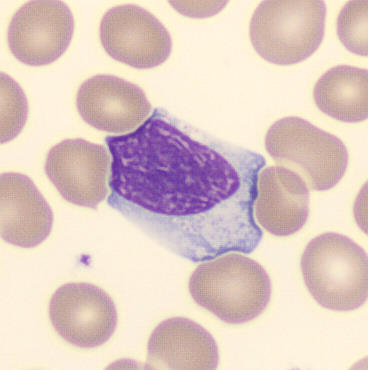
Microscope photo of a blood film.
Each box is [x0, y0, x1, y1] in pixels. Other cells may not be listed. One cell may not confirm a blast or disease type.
Hyperbasophilic/activated lymphocyte: [99, 105, 265, 266]